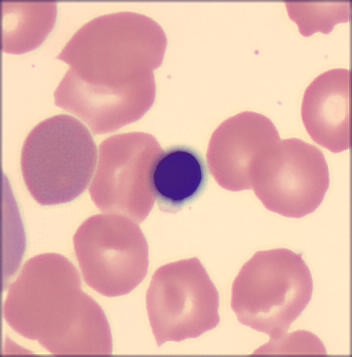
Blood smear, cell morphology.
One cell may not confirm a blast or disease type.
Classified as an erythroblast.